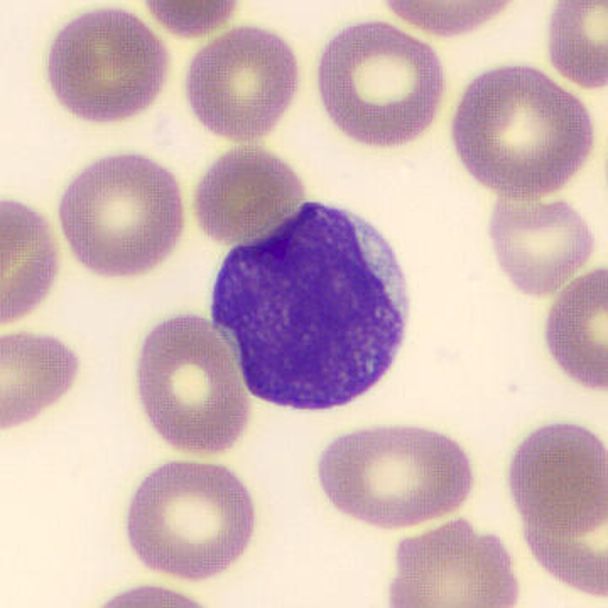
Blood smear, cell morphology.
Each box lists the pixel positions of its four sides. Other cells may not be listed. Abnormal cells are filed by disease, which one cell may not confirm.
Undifferentiated blast: left=199, top=200, right=407, bottom=419